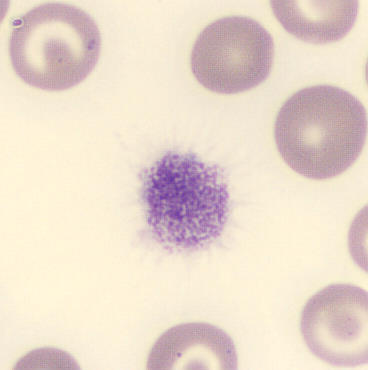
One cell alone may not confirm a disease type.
Stained blood film.
Giant platelet.